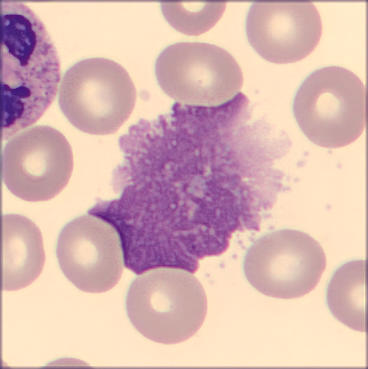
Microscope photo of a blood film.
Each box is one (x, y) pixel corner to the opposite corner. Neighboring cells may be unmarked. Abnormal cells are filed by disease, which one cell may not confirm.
Neutrophil: (4, 3) to (77, 116)
Lysed cell: (108, 96) to (284, 276)